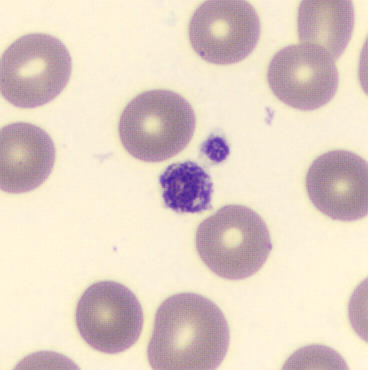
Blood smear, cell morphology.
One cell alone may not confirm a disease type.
Giant platelet.